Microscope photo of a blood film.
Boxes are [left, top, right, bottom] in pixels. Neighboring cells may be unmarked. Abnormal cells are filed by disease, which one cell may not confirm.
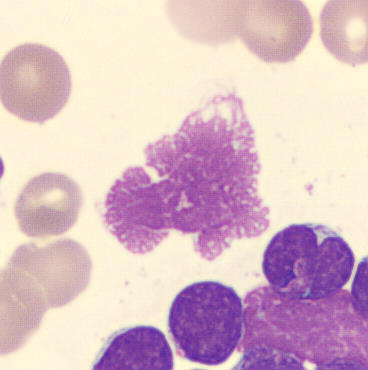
Lysed cell: [98, 92, 268, 258]